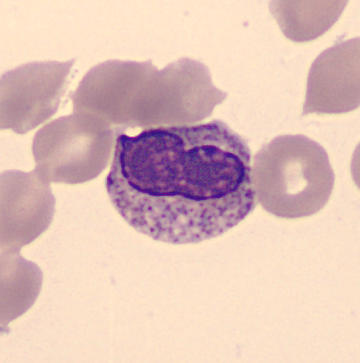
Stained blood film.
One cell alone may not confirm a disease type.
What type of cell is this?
This is a metamyelocyte.